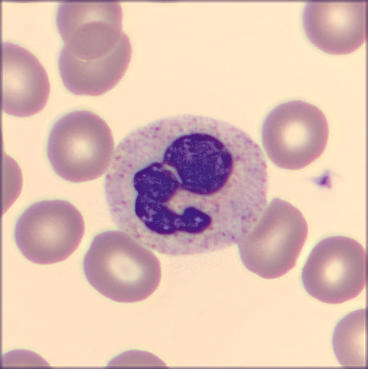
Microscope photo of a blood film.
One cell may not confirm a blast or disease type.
Neutrophil.